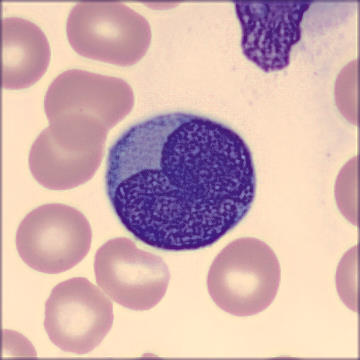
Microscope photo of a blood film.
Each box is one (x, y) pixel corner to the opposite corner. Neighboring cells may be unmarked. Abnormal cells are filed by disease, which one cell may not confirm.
Myeloblast: (103, 109) to (260, 253)